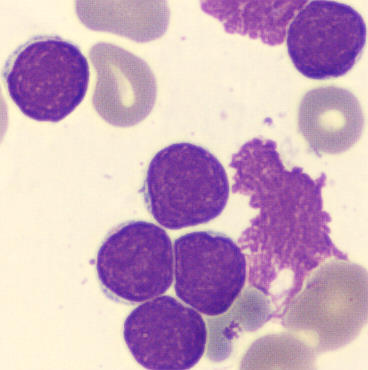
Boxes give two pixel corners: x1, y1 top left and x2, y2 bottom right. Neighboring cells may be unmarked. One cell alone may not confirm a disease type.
Microscope photo of a blood film.
x1=2 y1=33 x2=90 y2=122: follicular lymphoma cell
x1=92 y1=217 x2=174 y2=306: follicular lymphoma cell
x1=121 y1=293 x2=206 y2=369: follicular lymphoma cell
x1=142 y1=138 x2=229 y2=230: follicular lymphoma cell
x1=170 y1=226 x2=247 y2=315: follicular lymphoma cell
x1=285 y1=0 x2=365 y2=81: follicular lymphoma cell
6 cells are marked: follicular lymphoma cell (6).